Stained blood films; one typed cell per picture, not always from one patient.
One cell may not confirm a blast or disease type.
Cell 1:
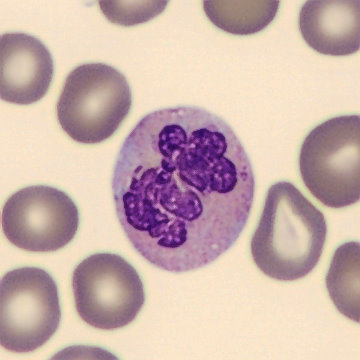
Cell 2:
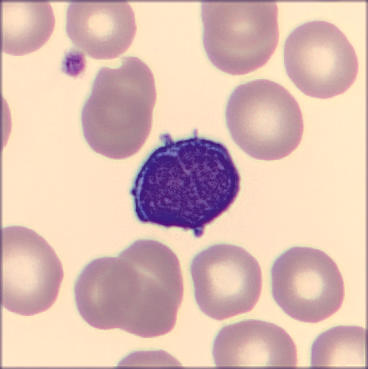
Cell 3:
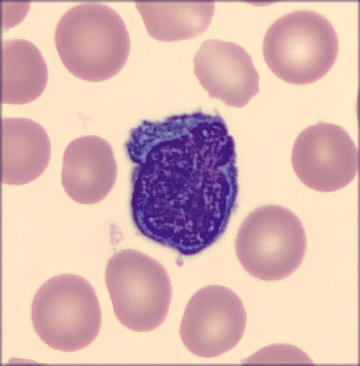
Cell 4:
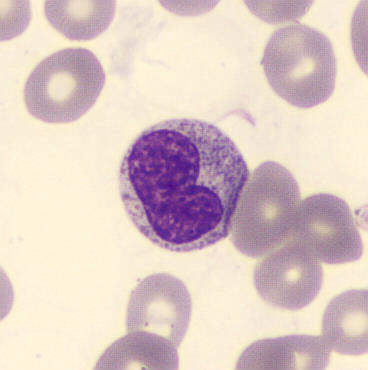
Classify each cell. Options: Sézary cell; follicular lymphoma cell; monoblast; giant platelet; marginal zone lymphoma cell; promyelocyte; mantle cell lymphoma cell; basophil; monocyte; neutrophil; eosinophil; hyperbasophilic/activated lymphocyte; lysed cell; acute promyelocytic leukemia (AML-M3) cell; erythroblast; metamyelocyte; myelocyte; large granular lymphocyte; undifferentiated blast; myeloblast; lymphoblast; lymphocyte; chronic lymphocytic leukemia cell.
Cell 1: neutrophil
Cell 2: chronic lymphocytic leukemia cell
Cell 3: hyperbasophilic/activated lymphocyte
Cell 4: metamyelocyte